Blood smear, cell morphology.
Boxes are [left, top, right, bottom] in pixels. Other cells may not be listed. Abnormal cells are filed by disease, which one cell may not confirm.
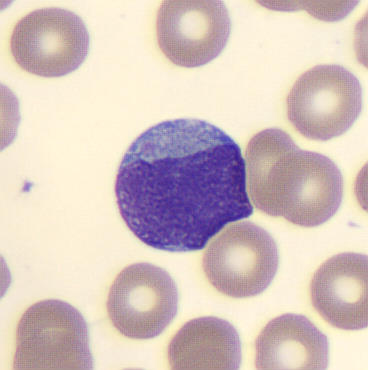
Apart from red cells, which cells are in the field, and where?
Myeloblast: [111, 116, 252, 255]